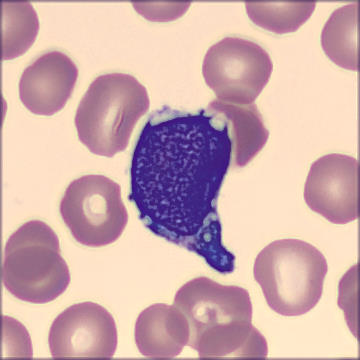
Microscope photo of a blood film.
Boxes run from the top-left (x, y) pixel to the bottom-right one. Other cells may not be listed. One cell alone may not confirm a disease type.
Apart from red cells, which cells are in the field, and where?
Lymphoblast: (127, 104) to (236, 270)